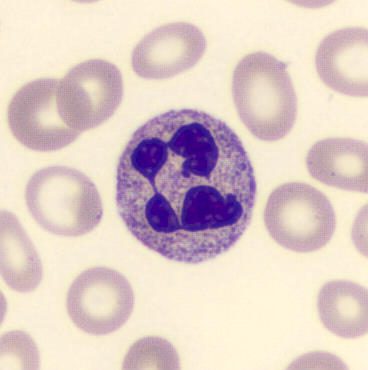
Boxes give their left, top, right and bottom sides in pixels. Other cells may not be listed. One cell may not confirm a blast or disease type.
Peripheral blood smear.
Neutrophil: left=113, top=105, right=260, bottom=267